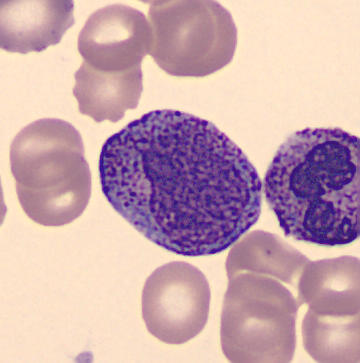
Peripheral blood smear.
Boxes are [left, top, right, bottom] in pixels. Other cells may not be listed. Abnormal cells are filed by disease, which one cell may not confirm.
[97, 105, 261, 255]: promyelocyte